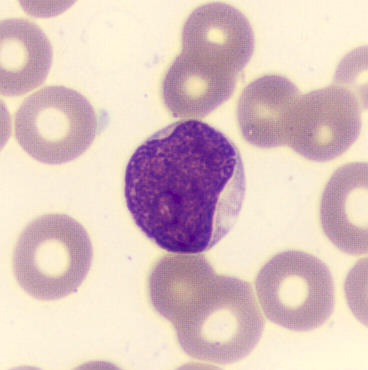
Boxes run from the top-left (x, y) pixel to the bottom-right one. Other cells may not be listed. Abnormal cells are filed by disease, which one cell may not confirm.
Peripheral blood smear.
Myeloblast: (120, 118) to (248, 255)